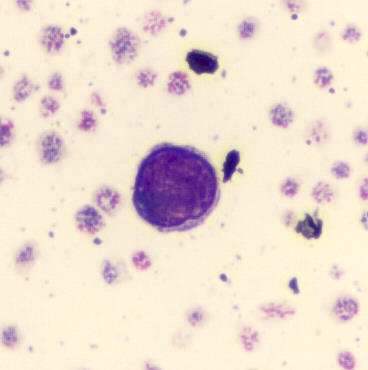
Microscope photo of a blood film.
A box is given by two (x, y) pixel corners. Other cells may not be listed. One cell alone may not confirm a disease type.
(130, 139)-(220, 235): Sézary cell